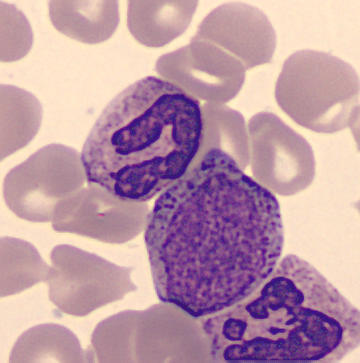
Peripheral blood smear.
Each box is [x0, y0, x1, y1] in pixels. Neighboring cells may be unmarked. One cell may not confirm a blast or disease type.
Myelocyte: [143, 152, 284, 317]